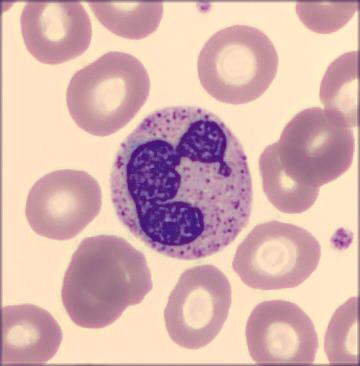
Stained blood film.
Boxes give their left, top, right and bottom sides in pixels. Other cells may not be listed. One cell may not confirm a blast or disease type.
Neutrophil: left=110, top=103, right=253, bottom=260